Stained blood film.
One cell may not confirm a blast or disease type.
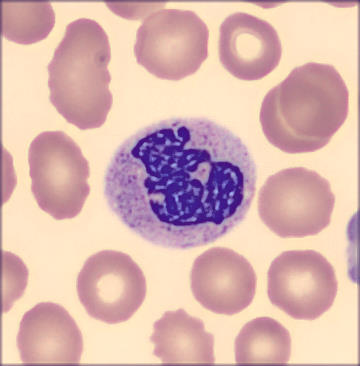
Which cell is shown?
Neutrophil.